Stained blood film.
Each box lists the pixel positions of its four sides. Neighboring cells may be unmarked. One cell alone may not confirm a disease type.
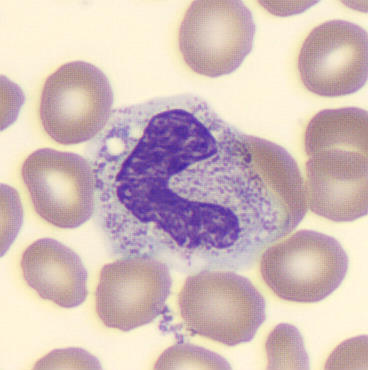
left=91, top=88, right=281, bottom=275: metamyelocyte